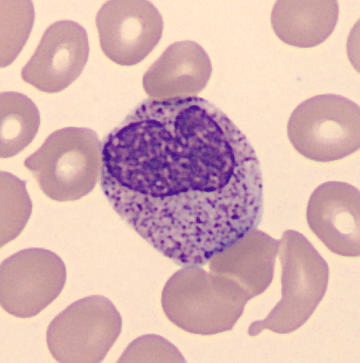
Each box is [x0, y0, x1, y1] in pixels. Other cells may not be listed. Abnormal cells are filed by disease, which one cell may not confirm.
Stained blood film.
[96, 92, 265, 266]: metamyelocyte